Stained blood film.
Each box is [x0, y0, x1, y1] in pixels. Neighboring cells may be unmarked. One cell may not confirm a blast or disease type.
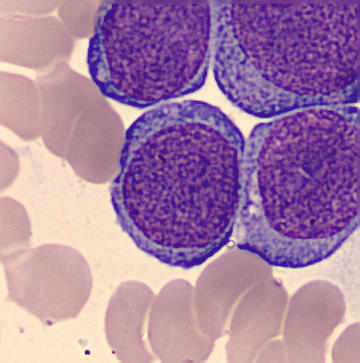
[87, 0, 212, 108]: monoblast
[106, 99, 249, 270]: monoblast
[243, 96, 350, 240]: monoblast
3 cells are marked: monoblast (3).